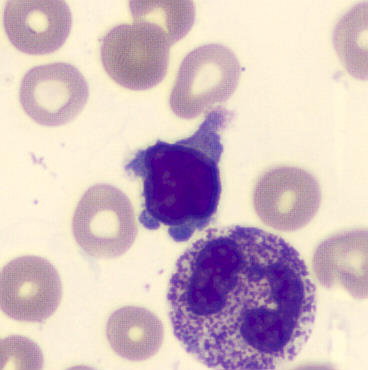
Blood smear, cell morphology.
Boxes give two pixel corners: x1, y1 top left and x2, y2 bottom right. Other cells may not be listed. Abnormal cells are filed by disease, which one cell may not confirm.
Lymphocyte: x1=123 y1=110 x2=228 y2=241
Neutrophil: x1=164 y1=222 x2=318 y2=370